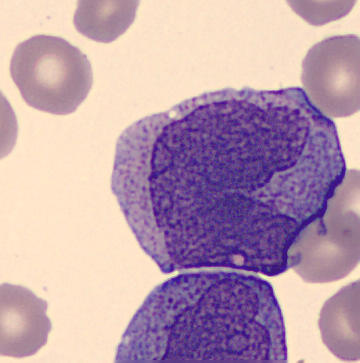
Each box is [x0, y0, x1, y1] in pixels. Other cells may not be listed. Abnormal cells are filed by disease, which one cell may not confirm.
Stained blood film.
Acute promyelocytic leukemia (AML-M3) cell: [79, 274, 309, 361]
Acute promyelocytic leukemia (AML-M3) cell: [113, 82, 341, 281]